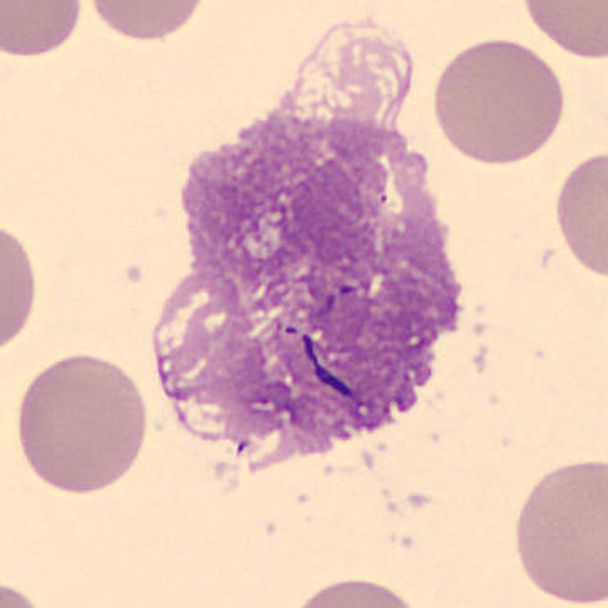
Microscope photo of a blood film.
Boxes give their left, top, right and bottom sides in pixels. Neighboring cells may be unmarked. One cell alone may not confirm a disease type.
left=159, top=98, right=460, bottom=472: lysed cell